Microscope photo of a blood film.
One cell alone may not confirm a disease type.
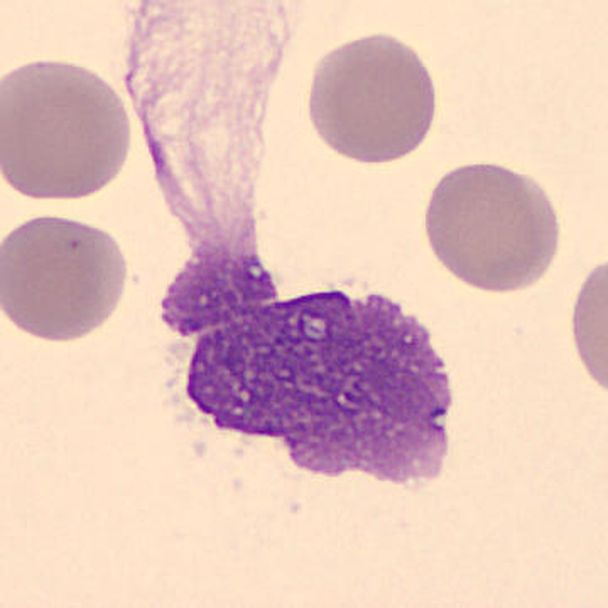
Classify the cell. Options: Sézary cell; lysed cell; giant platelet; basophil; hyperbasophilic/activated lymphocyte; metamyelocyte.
Lysed cell.